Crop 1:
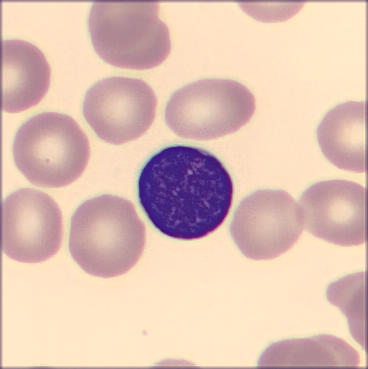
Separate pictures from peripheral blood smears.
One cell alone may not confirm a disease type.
Lymphoblast.
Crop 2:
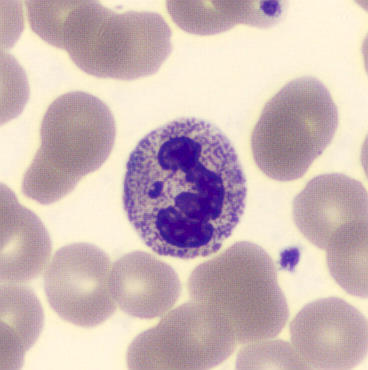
Neutrophil.
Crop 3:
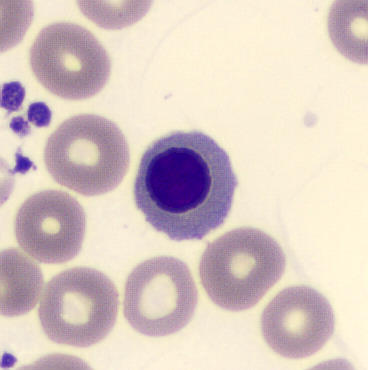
Erythroblast.